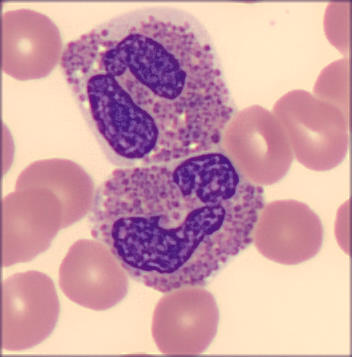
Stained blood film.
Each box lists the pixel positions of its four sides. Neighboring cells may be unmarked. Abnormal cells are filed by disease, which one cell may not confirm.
left=61, top=5, right=234, bottom=171: eosinophil
left=87, top=143, right=264, bottom=294: eosinophil